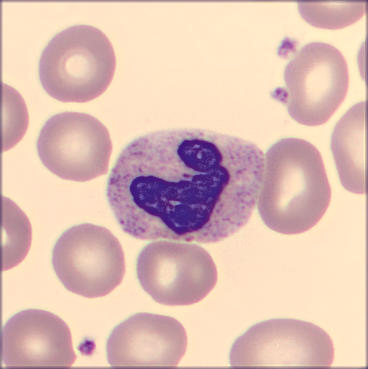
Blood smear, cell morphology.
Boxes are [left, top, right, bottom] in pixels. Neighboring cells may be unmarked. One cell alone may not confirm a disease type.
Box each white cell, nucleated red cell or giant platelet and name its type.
Neutrophil: [105, 126, 263, 244]